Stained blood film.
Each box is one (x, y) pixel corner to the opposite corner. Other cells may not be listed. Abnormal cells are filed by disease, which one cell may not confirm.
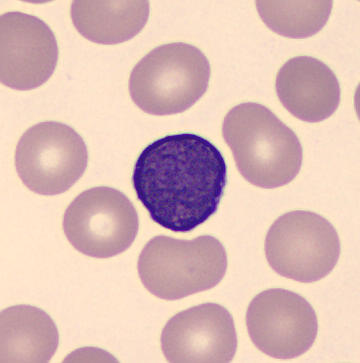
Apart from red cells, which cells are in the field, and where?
Sézary cell: (131, 132) to (228, 233)